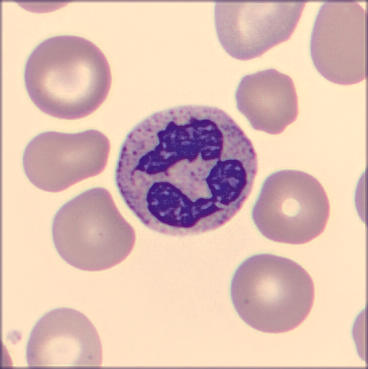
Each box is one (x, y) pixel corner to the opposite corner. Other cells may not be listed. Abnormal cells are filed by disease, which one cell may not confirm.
Stained blood film.
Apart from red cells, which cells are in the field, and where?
Neutrophil: (114, 102) to (258, 240)